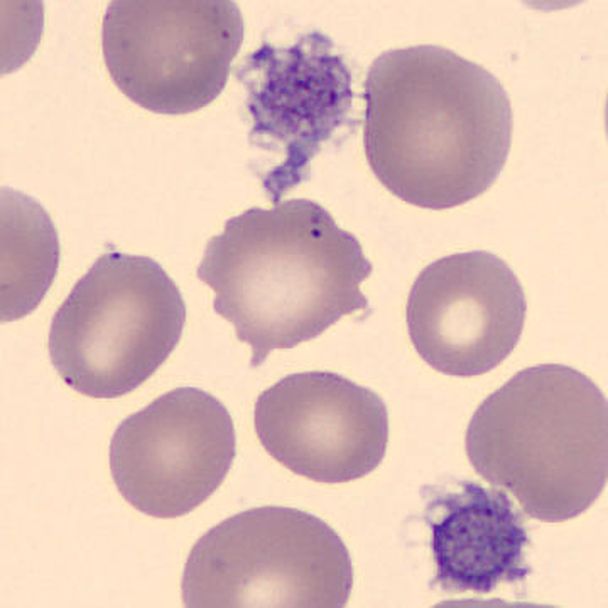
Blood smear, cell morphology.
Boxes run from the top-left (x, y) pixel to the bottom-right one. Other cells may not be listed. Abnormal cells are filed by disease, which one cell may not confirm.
(415, 475) to (530, 598): giant platelet